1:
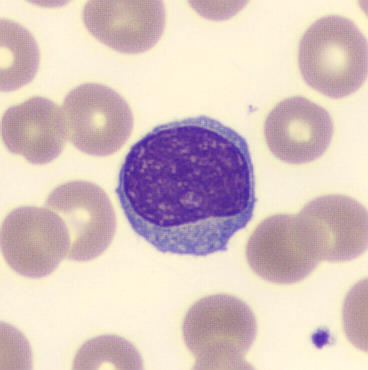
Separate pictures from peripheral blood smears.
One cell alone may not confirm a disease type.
Marginal zone lymphoma cell.
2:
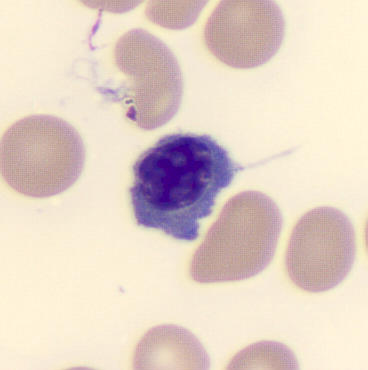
Erythroblast.
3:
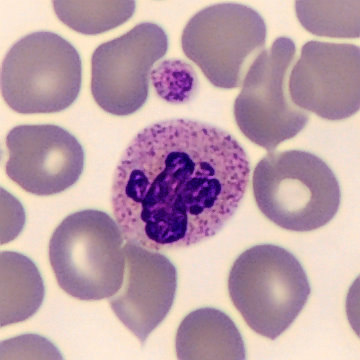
Neutrophil.
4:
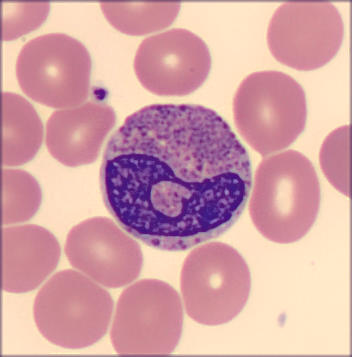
Eosinophil.